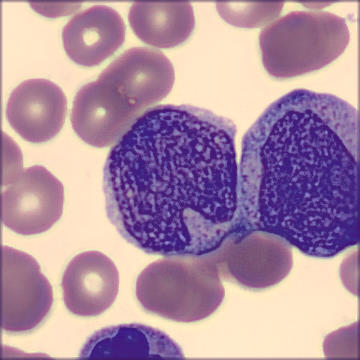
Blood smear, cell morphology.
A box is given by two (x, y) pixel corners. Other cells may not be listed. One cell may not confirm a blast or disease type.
(102, 104)-(239, 257): acute promyelocytic leukemia (AML-M3) cell
(231, 88)-(360, 259): acute promyelocytic leukemia (AML-M3) cell